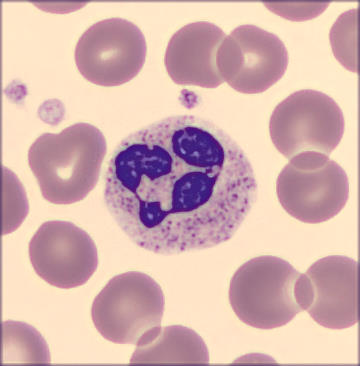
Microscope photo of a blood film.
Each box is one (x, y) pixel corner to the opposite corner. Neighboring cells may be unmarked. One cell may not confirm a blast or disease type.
(101, 114) to (255, 258): neutrophil